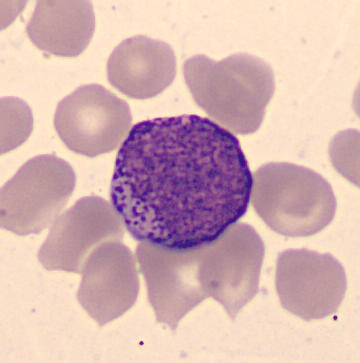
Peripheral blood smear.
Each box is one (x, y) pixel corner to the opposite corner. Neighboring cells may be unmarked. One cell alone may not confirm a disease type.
Promyelocyte: (108, 113) to (254, 253)